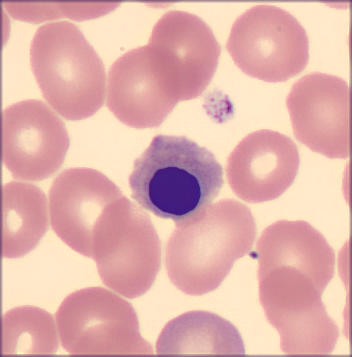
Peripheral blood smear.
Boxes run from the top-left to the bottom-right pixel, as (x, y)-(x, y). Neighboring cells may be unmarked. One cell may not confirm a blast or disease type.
Erythroblast: (128, 134)-(221, 221)